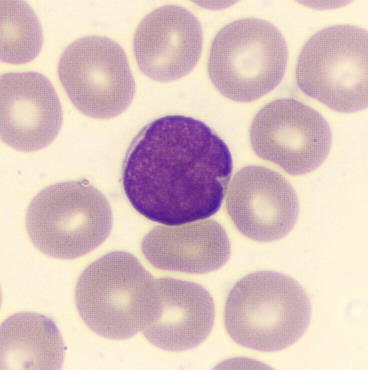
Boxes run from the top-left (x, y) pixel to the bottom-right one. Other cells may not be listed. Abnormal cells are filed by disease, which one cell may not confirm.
Blood smear, cell morphology.
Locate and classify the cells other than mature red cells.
Mantle cell lymphoma cell: (118, 112) to (234, 225)